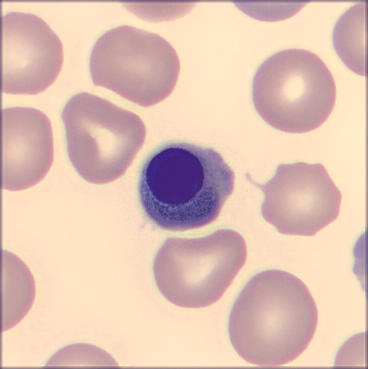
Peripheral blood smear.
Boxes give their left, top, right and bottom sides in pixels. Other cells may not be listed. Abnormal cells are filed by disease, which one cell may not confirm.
Erythroblast: left=136, top=137, right=234, bottom=230